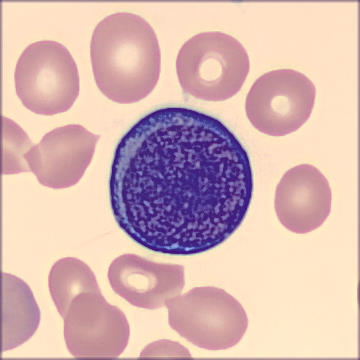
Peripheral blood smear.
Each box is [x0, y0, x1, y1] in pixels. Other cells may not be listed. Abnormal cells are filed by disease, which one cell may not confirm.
Lymphoblast: [107, 105, 256, 256]